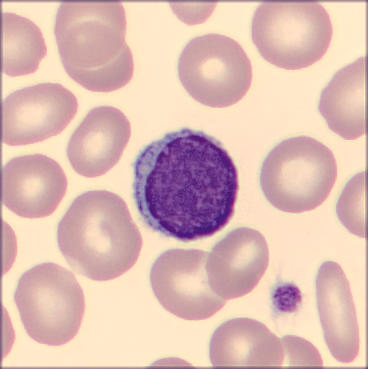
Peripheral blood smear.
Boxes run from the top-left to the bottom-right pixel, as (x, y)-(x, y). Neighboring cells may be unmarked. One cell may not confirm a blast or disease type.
Lymphocyte: (131, 126)-(238, 241)